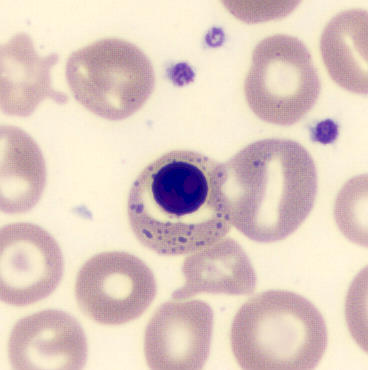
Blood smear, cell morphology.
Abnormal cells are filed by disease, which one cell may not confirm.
Erythroblast.